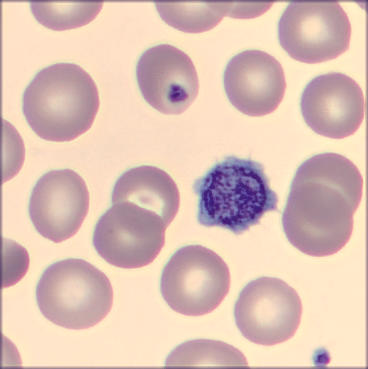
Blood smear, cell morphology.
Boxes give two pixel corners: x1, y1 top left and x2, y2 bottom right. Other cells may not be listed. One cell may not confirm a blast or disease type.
Giant platelet: x1=190 y1=154 x2=276 y2=234